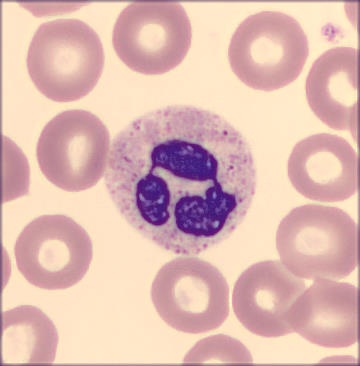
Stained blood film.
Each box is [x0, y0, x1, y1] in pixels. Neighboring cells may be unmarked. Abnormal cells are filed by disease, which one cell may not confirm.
[103, 102, 257, 256]: neutrophil